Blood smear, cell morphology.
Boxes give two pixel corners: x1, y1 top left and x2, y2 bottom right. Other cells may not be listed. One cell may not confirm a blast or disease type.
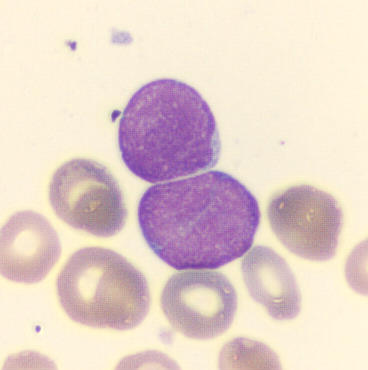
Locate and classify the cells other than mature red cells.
Lymphoblast: x1=114 y1=76 x2=223 y2=184
Lymphoblast: x1=136 y1=169 x2=261 y2=271